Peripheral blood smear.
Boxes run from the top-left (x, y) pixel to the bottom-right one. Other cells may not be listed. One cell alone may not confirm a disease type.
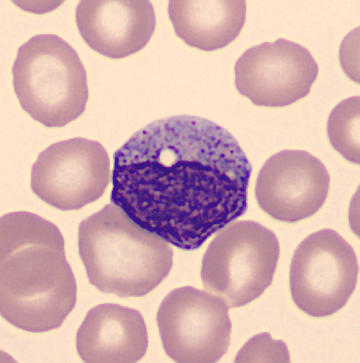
Myelocyte: (109, 113) to (252, 252)